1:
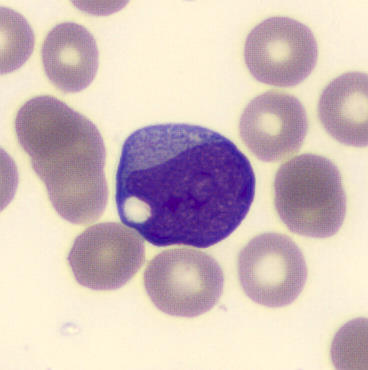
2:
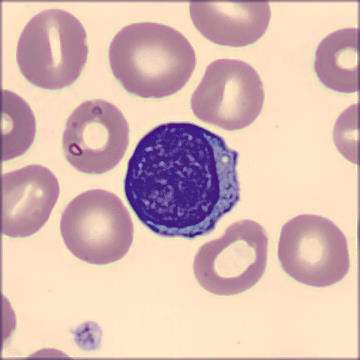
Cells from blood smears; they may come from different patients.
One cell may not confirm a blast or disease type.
1: undifferentiated blast
2: lymphocyte